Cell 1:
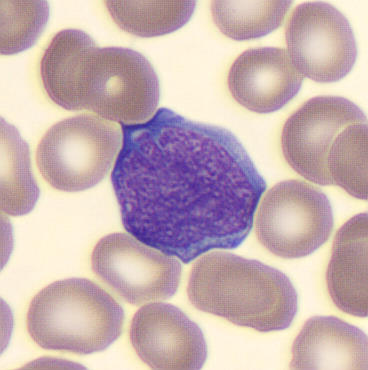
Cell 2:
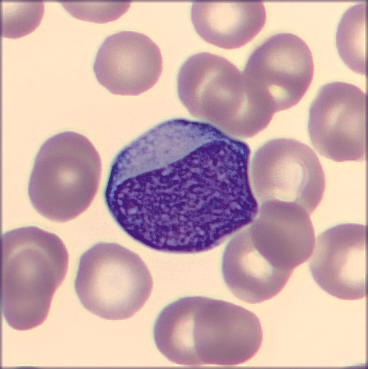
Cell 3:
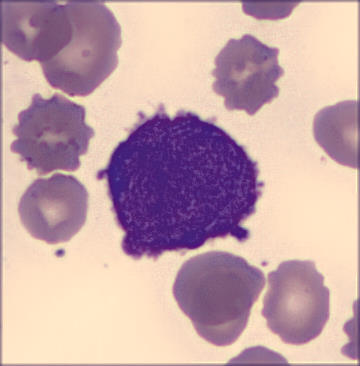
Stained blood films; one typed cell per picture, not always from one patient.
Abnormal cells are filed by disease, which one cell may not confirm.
Cell 1: myeloblast
Cell 2: myeloblast
Cell 3: acute promyelocytic leukemia (AML-M3) cell